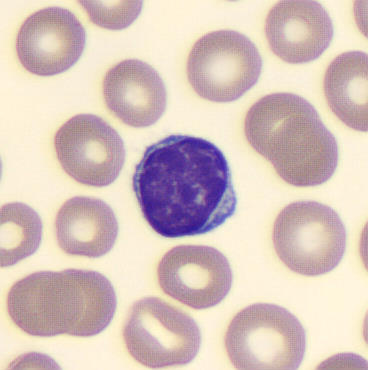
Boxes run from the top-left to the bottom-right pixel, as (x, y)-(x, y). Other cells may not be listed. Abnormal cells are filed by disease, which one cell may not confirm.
Blood smear, cell morphology.
(129, 131)-(241, 240): chronic lymphocytic leukemia cell